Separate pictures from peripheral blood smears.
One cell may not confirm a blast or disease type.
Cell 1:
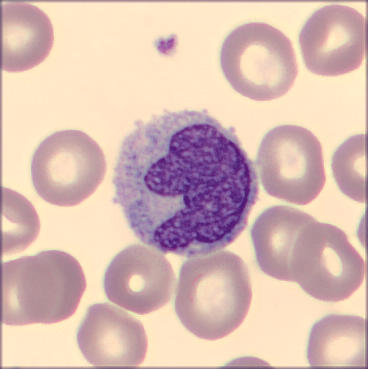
Monocyte.
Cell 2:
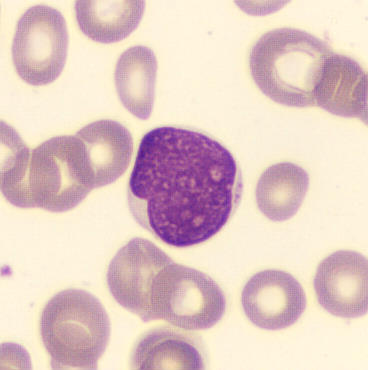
Lymphoblast.